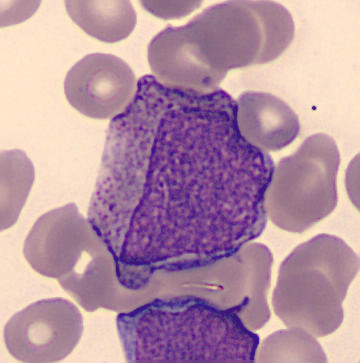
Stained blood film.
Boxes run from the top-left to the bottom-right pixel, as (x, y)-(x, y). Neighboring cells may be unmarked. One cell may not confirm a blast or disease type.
(86, 74)-(269, 277): promyelocyte